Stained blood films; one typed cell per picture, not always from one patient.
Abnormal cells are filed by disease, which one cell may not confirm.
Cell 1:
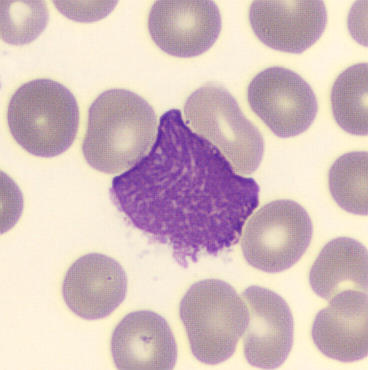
Lysed cell.
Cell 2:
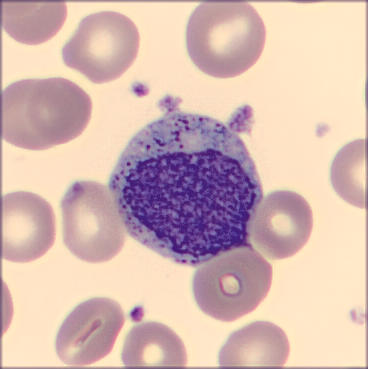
Myelocyte.